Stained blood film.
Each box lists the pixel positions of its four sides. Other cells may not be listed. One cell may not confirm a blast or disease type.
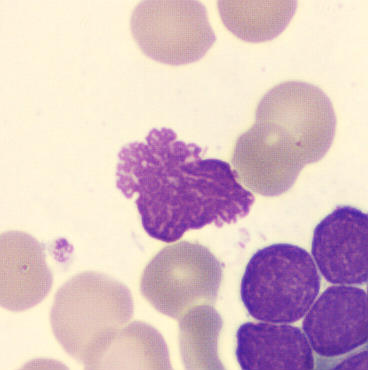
left=114, top=125, right=251, bottom=243: lysed cell